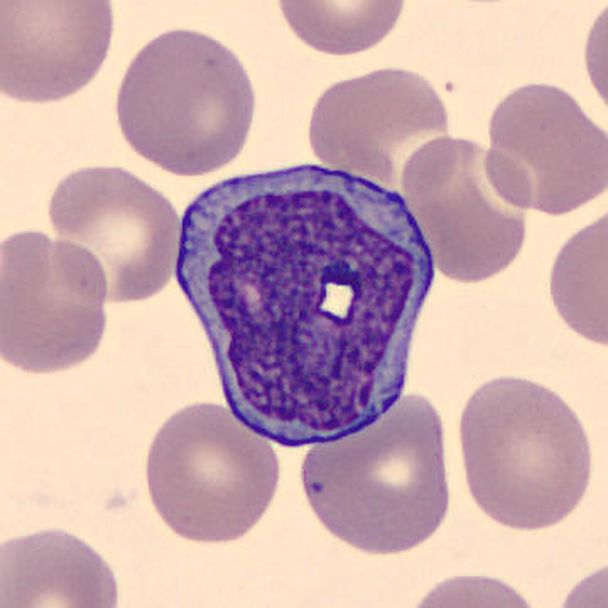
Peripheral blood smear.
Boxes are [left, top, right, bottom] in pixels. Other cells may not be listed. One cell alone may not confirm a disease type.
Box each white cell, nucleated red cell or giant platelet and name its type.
Hyperbasophilic/activated lymphocyte: [175, 162, 435, 449]